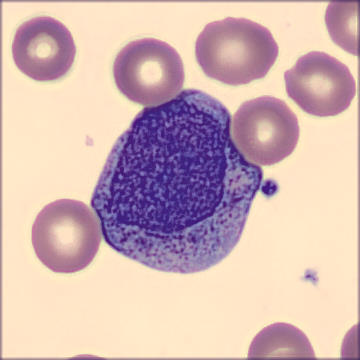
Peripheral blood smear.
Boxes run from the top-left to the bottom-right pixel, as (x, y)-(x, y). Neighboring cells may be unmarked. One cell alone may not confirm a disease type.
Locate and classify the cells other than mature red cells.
Acute promyelocytic leukemia (AML-M3) cell: (90, 87)-(259, 276)